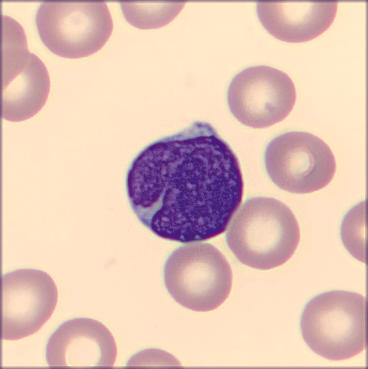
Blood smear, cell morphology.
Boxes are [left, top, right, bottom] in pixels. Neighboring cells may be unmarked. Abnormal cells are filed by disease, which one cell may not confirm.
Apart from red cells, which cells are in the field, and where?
Lymphoblast: [125, 120, 244, 242]